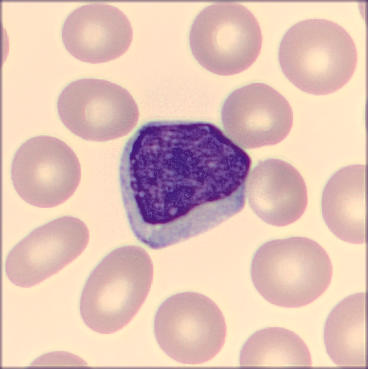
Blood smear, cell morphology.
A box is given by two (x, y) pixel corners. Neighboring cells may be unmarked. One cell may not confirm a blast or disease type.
Chronic lymphocytic leukemia cell: (117, 116)-(253, 248)